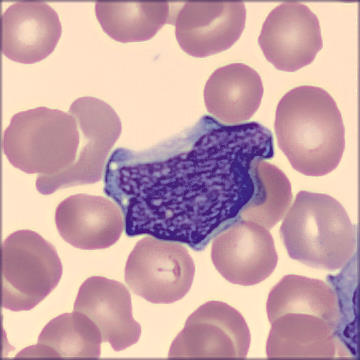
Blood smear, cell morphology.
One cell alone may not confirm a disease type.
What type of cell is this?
Lymphoblast.